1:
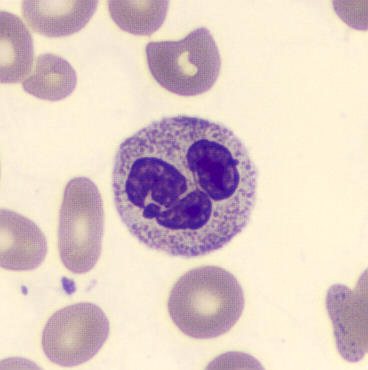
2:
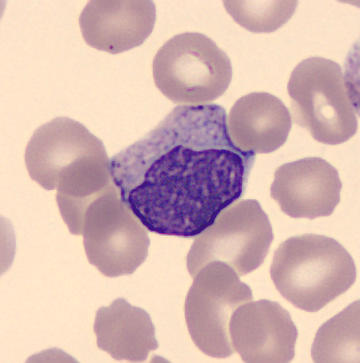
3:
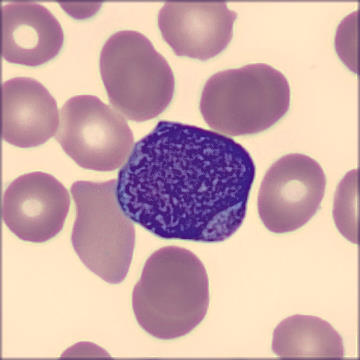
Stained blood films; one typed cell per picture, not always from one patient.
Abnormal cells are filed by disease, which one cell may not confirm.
1: neutrophil
2: myelocyte
3: acute promyelocytic leukemia (AML-M3) cell